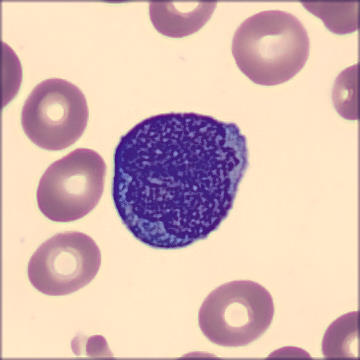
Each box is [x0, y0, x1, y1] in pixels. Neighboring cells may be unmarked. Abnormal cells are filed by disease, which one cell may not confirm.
Microscope photo of a blood film.
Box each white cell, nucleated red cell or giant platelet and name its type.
Acute promyelocytic leukemia (AML-M3) cell: [108, 110, 248, 252]